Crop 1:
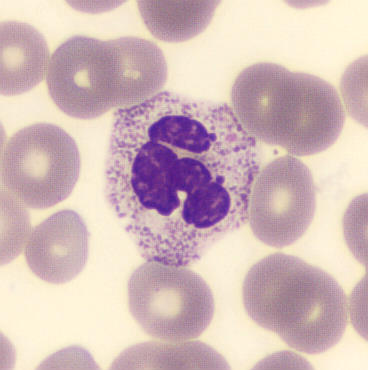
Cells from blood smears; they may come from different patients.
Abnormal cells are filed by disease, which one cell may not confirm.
Neutrophil.
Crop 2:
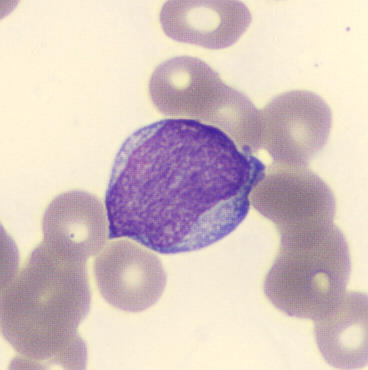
Undifferentiated blast.
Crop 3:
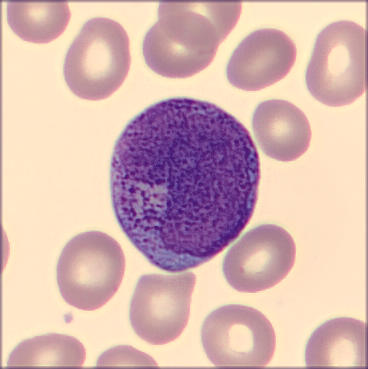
Acute promyelocytic leukemia (AML-M3) cell.